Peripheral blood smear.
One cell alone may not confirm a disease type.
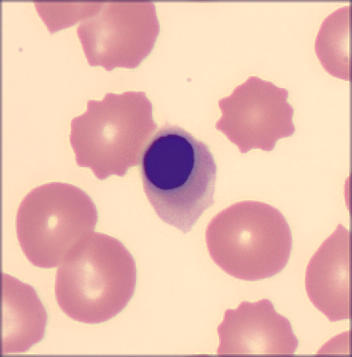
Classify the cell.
The cell is an erythroblast.